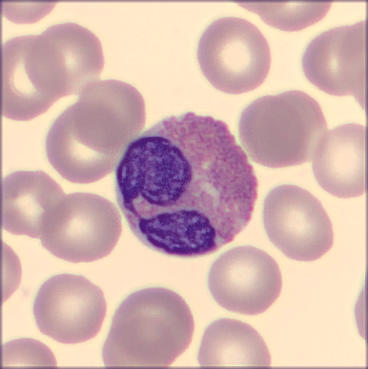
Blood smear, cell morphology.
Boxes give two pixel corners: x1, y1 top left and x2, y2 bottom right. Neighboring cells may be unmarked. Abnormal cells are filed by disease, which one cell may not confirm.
x1=114 y1=110 x2=258 y2=260: eosinophil